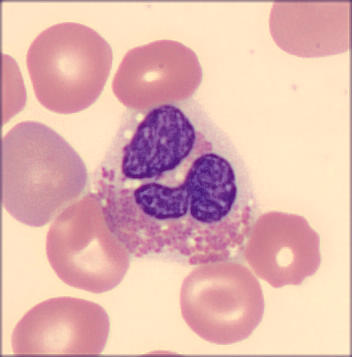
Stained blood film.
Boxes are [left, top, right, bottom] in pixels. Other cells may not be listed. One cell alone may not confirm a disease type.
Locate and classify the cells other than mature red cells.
Eosinophil: [94, 98, 256, 268]